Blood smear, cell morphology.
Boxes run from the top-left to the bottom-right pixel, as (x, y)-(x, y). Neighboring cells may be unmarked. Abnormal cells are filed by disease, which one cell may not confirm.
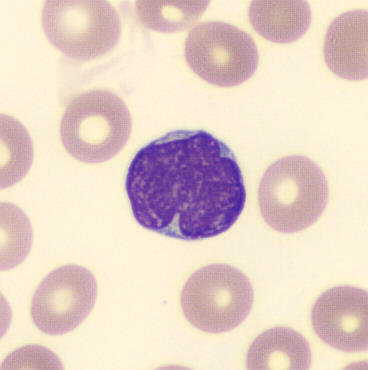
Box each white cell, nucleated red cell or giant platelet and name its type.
Mantle cell lymphoma cell: (124, 125)-(248, 242)